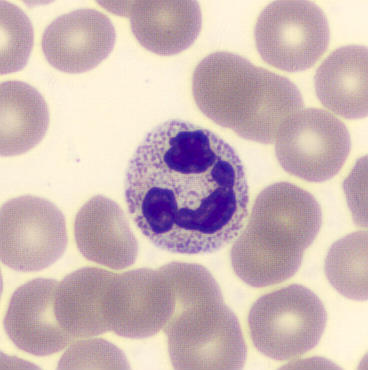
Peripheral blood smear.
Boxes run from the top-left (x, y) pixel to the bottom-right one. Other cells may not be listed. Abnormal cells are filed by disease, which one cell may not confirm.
Neutrophil: (123, 117) to (250, 257)